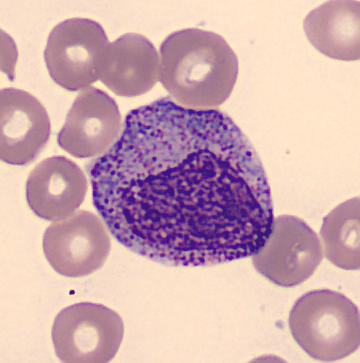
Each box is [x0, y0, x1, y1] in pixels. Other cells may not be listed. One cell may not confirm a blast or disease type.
Peripheral blood smear.
Promyelocyte: [84, 95, 275, 270]